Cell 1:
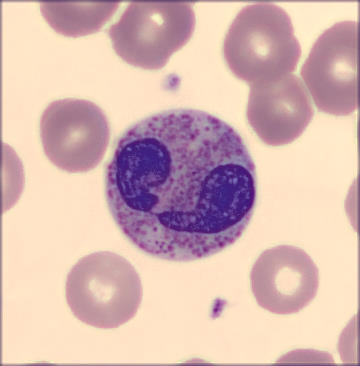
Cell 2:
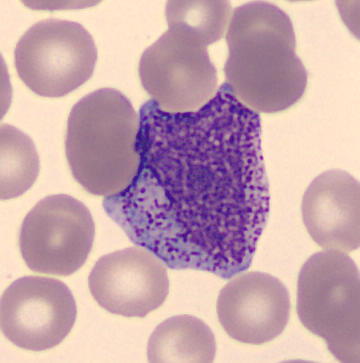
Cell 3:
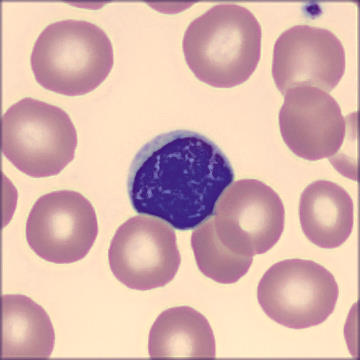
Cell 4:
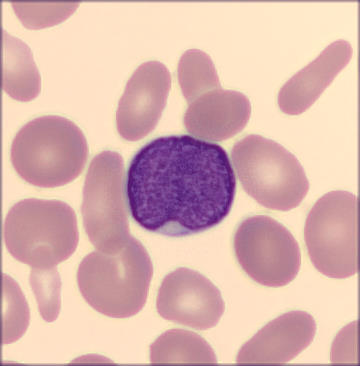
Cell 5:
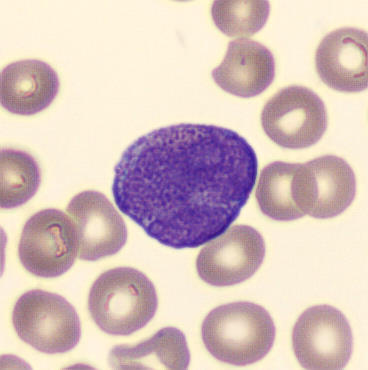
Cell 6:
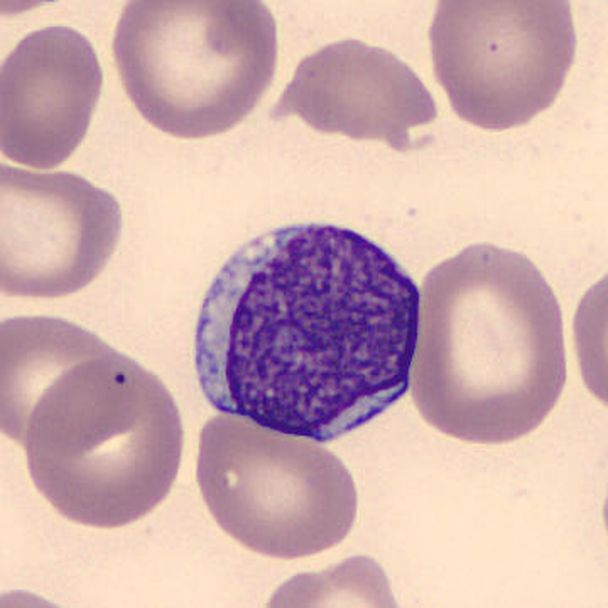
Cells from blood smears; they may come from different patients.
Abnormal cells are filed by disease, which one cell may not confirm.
Cell 1: eosinophil
Cell 2: myelocyte
Cell 3: chronic lymphocytic leukemia cell
Cell 4: lymphoblast
Cell 5: acute promyelocytic leukemia (AML-M3) cell
Cell 6: myeloblast